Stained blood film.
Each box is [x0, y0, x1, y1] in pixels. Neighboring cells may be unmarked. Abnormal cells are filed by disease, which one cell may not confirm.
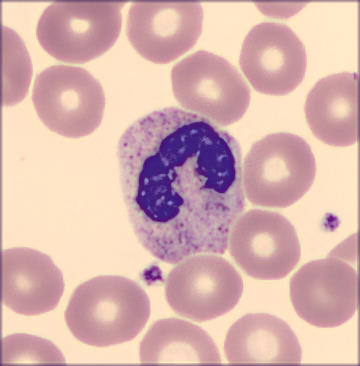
[116, 106, 245, 264]: neutrophil